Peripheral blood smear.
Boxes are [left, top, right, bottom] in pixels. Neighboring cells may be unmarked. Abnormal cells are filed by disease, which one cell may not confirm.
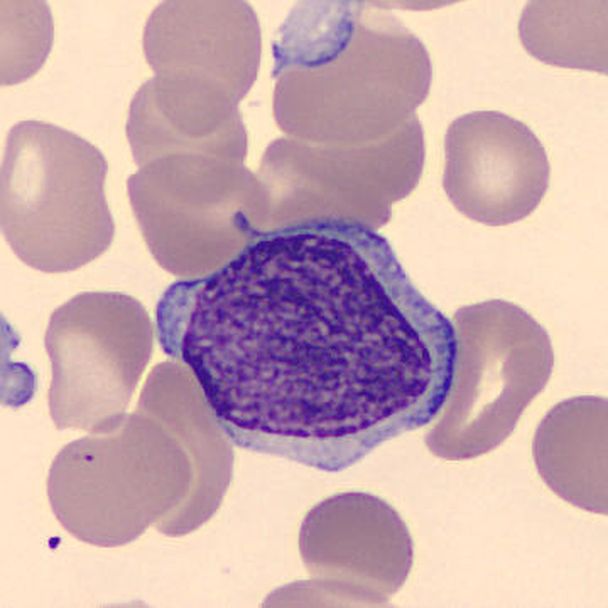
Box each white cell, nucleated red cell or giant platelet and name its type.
Monoblast: [155, 209, 461, 474]